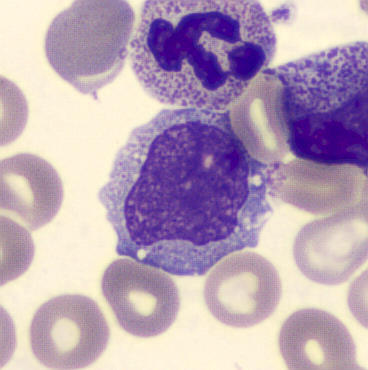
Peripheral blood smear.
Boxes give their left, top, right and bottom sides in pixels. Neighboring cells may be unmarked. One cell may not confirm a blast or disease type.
Monocyte: left=97, top=102, right=279, bottom=278